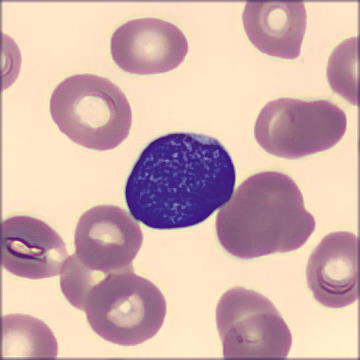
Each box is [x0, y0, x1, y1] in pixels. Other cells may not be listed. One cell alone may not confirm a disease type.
Blood smear, cell morphology.
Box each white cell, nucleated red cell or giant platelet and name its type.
Undifferentiated blast: [124, 130, 236, 231]